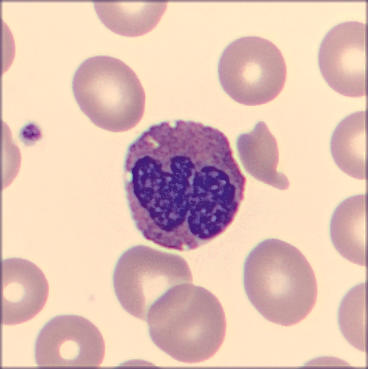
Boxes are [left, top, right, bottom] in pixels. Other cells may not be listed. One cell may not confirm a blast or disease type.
Peripheral blood smear.
[122, 118, 246, 252]: eosinophil